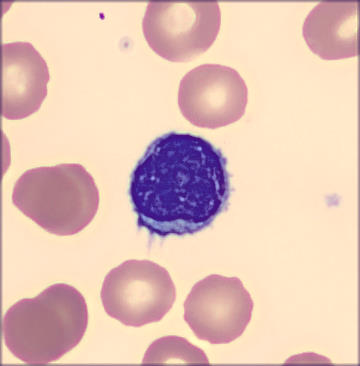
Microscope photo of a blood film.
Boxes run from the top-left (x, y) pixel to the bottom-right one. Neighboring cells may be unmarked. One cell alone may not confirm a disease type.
Lymphocyte: (126, 130) to (233, 239)